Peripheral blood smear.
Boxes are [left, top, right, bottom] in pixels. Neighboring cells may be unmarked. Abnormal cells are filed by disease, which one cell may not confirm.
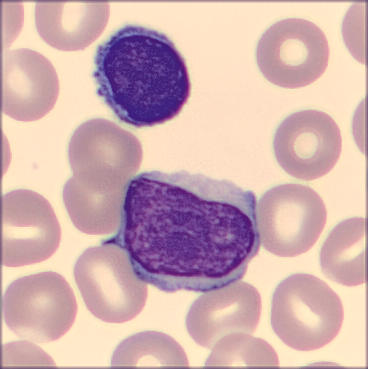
[91, 23, 190, 128]: chronic lymphocytic leukemia cell
[120, 167, 257, 294]: chronic lymphocytic leukemia cell